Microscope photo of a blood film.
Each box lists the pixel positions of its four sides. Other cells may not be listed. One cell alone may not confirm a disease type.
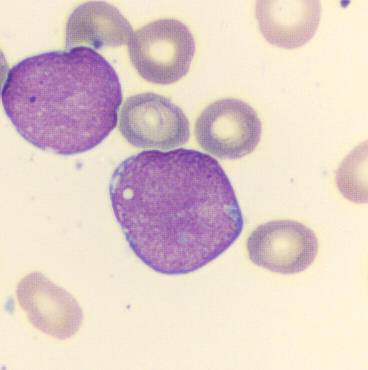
Lymphoblast: left=2, top=38, right=123, bottom=149
Lymphoblast: left=107, top=146, right=243, bottom=278